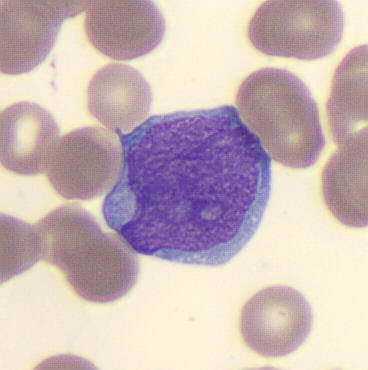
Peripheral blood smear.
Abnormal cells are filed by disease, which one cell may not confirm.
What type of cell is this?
The cell is an undifferentiated blast.